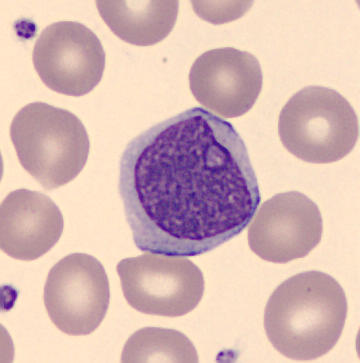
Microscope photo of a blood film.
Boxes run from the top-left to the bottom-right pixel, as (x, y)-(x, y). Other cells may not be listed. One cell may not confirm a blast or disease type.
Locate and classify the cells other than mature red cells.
Mantle cell lymphoma cell: (116, 106)-(260, 258)